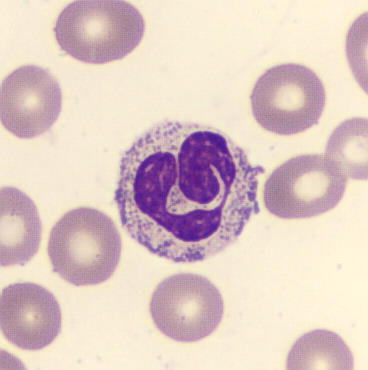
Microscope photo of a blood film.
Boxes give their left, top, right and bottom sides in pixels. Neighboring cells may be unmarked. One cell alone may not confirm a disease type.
left=114, top=117, right=259, bottom=265: neutrophil